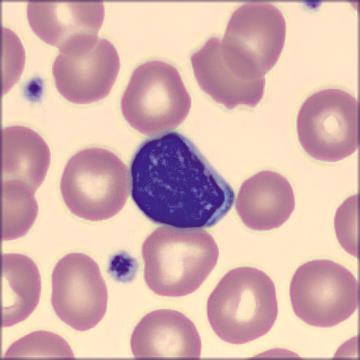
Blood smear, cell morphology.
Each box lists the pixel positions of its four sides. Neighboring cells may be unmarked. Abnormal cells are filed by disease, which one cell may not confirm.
Chronic lymphocytic leukemia cell: left=127, top=129, right=234, bottom=229